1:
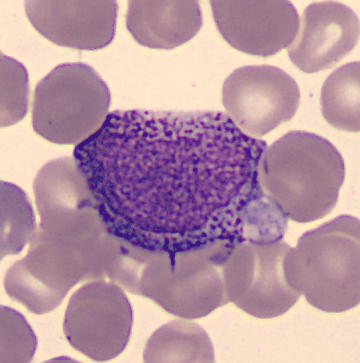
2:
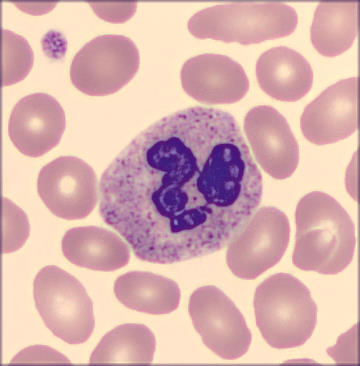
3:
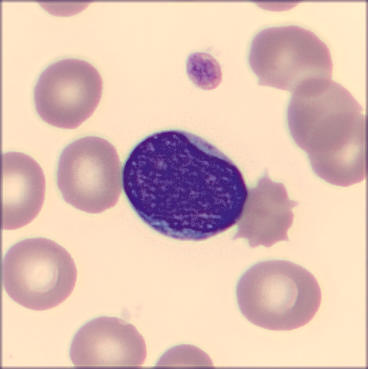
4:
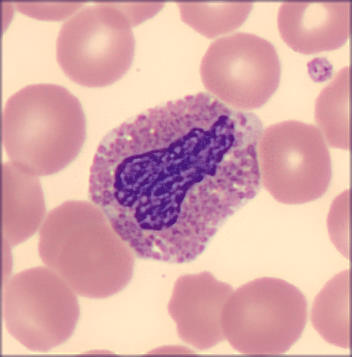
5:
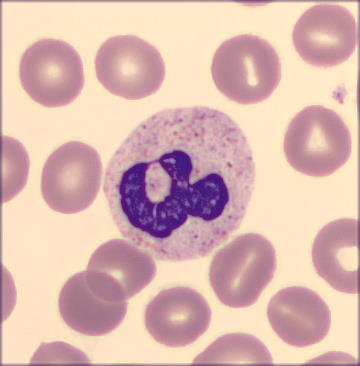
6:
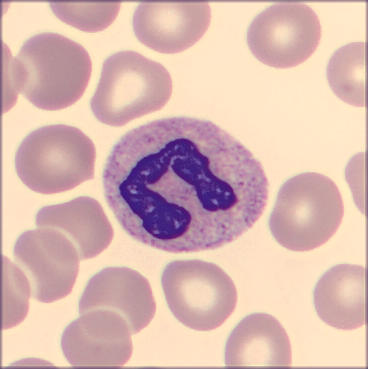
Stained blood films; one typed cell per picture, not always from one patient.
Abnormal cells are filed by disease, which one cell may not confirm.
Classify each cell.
1: promyelocyte
2: neutrophil
3: lymphoblast
4: eosinophil
5: neutrophil
6: neutrophil